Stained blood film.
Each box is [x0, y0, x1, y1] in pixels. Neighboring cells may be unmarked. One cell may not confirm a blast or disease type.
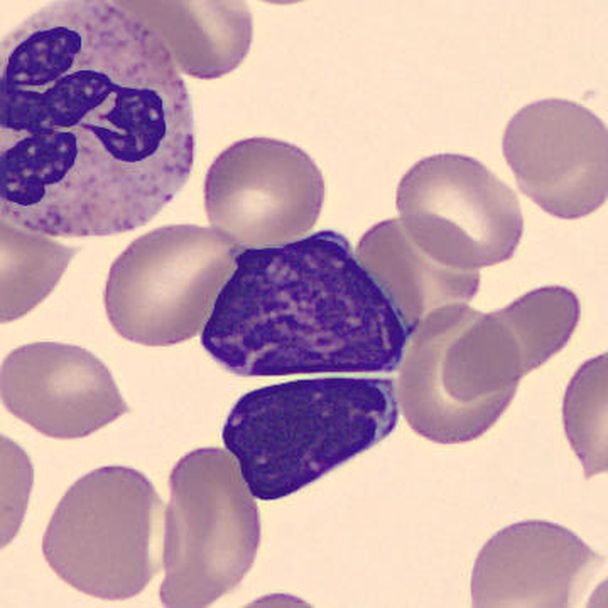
Chronic lymphocytic leukemia cell: [202, 226, 410, 393]
Chronic lymphocytic leukemia cell: [218, 376, 402, 502]